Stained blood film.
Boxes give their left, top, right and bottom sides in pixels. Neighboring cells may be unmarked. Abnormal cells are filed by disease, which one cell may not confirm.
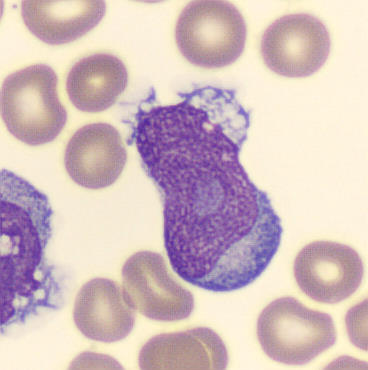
left=128, top=79, right=286, bottom=296: undifferentiated blast